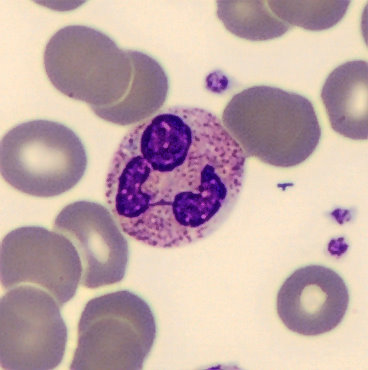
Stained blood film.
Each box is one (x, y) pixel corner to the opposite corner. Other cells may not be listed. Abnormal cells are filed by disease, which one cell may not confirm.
(103, 103) to (246, 251): neutrophil